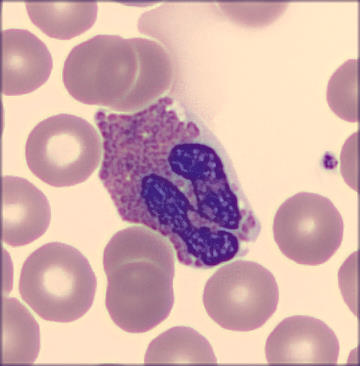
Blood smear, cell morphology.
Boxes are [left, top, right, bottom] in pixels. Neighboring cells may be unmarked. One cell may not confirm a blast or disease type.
[96, 98, 258, 272]: eosinophil